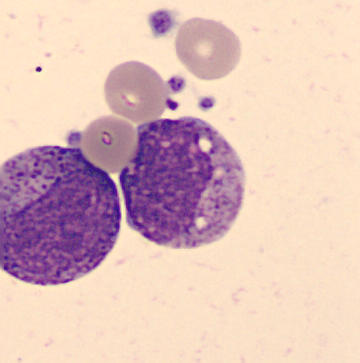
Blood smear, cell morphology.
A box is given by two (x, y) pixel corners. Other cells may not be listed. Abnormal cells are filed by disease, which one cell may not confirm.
(0, 140)-(124, 288): myelocyte
(119, 116)-(247, 252): myelocyte